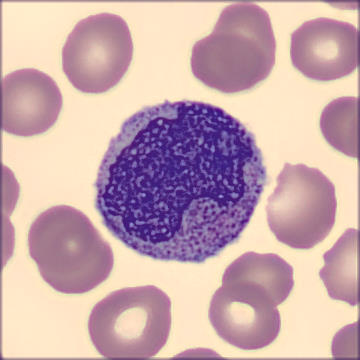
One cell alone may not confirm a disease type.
Stained blood film.
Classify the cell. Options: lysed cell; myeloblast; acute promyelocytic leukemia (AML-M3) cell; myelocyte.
Acute promyelocytic leukemia (AML-M3) cell.